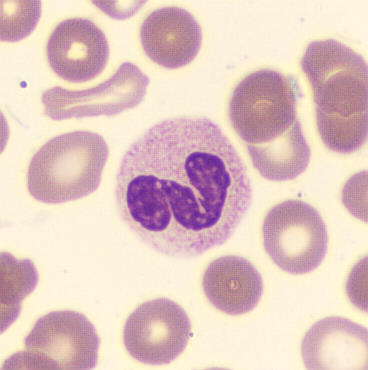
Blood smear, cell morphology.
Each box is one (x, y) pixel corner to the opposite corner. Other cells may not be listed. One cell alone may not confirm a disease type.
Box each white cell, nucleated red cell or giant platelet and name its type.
Neutrophil: (112, 114) to (253, 262)